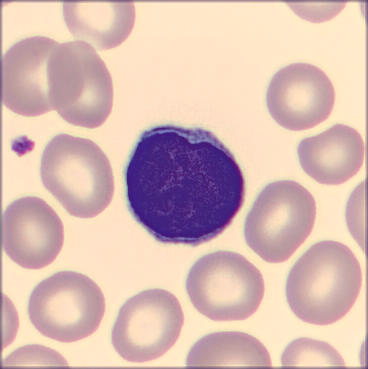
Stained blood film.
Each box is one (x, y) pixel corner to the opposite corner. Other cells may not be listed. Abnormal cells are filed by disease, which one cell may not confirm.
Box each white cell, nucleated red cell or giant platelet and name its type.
Sézary cell: (122, 121) to (246, 245)